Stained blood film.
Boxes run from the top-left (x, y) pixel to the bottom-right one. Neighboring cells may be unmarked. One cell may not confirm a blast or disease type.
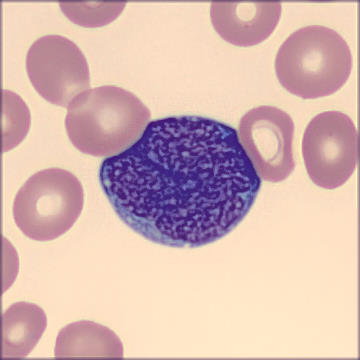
(98, 112) to (262, 251): undifferentiated blast